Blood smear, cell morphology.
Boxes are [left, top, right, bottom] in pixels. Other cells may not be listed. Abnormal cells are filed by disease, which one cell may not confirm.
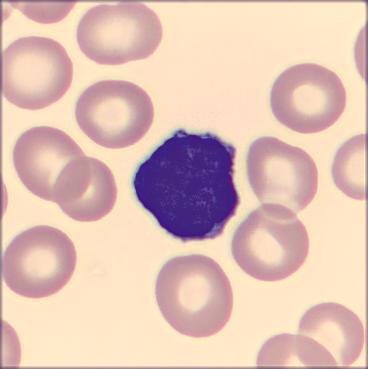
[131, 126, 239, 241]: Sézary cell